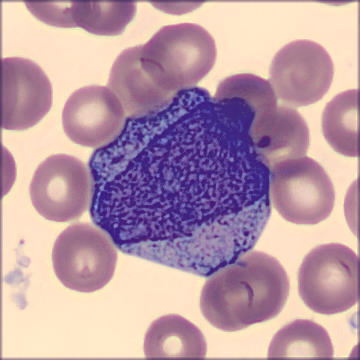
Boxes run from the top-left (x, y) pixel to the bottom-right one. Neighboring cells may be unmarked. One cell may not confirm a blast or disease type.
Stained blood film.
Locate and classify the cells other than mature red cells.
Acute promyelocytic leukemia (AML-M3) cell: (84, 82) to (271, 277)